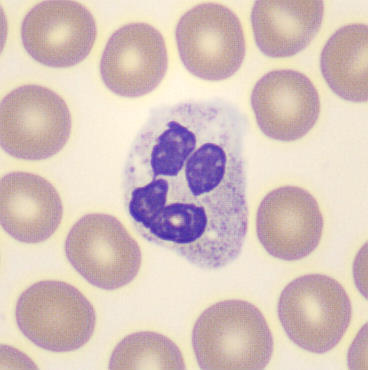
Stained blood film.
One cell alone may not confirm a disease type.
Classified as a neutrophil.